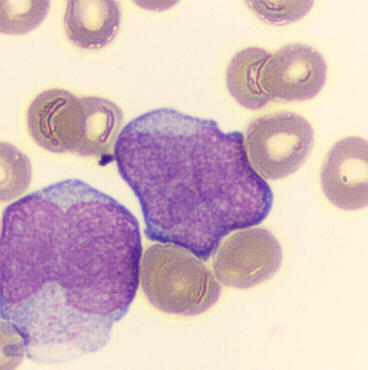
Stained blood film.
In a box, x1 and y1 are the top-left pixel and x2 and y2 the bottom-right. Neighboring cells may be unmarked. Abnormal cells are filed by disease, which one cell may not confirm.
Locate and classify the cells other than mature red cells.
Lysed cell: x1=6 y1=166 x2=129 y2=356
Acute promyelocytic leukemia (AML-M3) cell: x1=113 y1=104 x2=274 y2=258